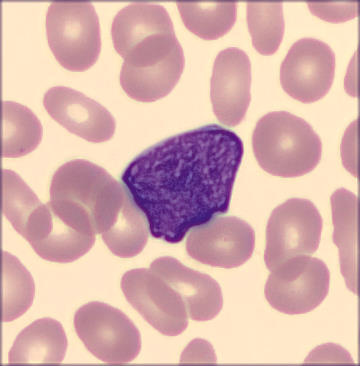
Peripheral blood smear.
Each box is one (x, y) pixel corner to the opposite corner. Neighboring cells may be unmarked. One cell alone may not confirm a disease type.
(121, 123) to (244, 242): lymphoblast